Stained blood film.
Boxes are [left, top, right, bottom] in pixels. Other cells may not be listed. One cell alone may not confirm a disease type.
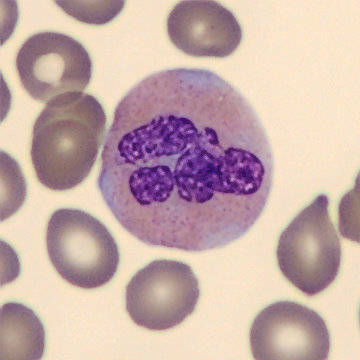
Eosinophil: [97, 65, 273, 252]